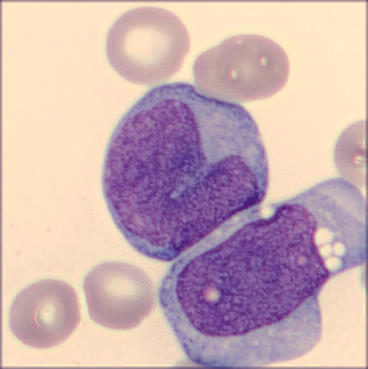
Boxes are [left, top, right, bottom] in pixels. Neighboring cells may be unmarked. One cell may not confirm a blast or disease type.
Stained blood film.
Monoblast: [97, 81, 270, 261]
Monoblast: [156, 204, 329, 366]